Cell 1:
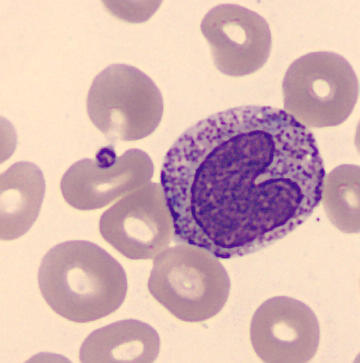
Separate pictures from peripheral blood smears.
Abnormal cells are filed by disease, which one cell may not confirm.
Metamyelocyte.
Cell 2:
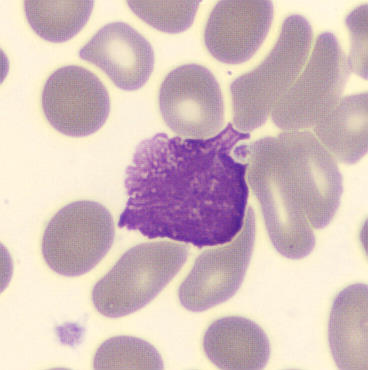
Lysed cell.
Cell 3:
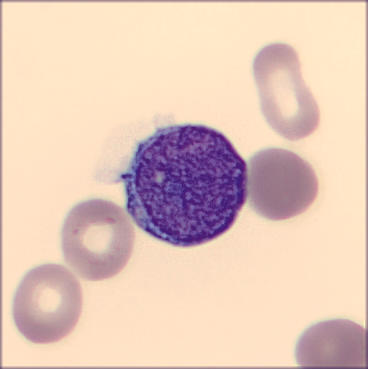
Undifferentiated blast.
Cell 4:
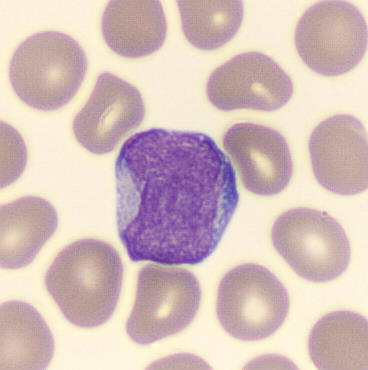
Undifferentiated blast.
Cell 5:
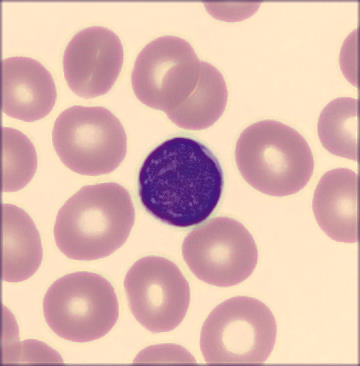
Follicular lymphoma cell.
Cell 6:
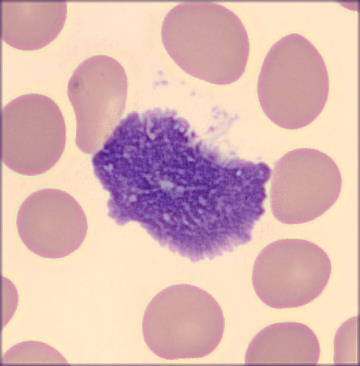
Lysed cell.
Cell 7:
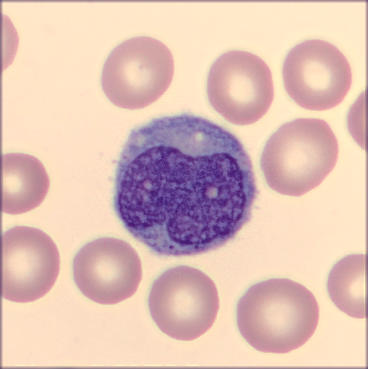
Monocyte.
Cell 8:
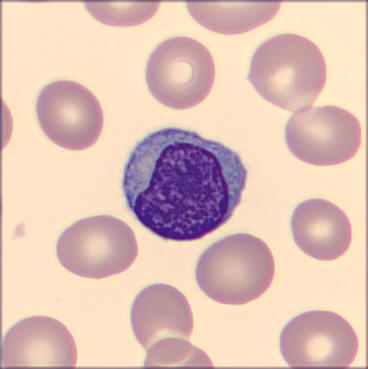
Lymphocyte.